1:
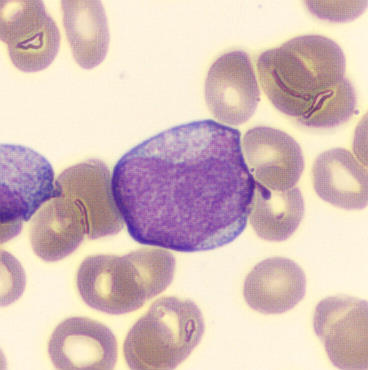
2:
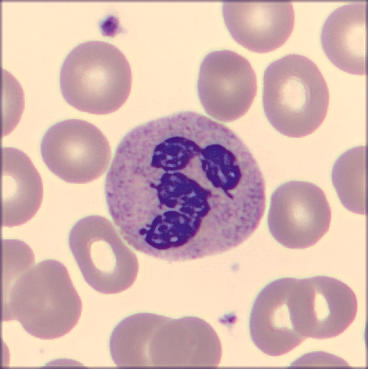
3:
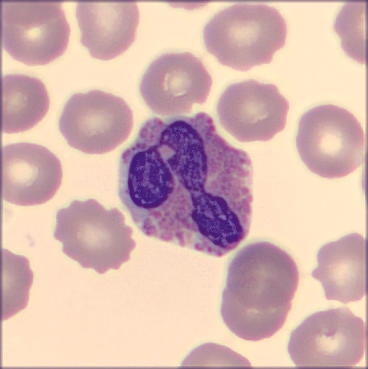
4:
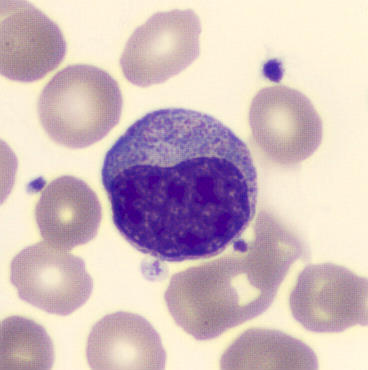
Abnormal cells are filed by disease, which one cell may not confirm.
Cells from blood smears; they may come from different patients.
1: acute promyelocytic leukemia (AML-M3) cell
2: neutrophil
3: eosinophil
4: promyelocyte